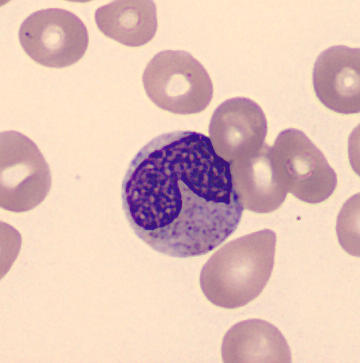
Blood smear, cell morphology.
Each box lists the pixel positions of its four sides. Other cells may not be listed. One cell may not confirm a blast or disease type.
Metamyelocyte: left=120, top=128, right=244, bottom=259